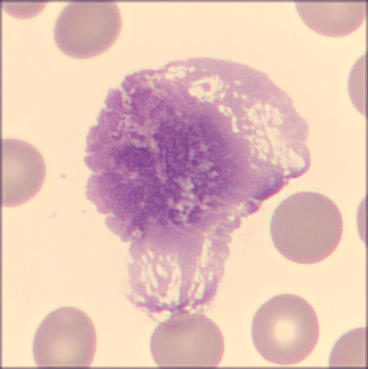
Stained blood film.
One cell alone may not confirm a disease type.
Cell type: lysed cell.